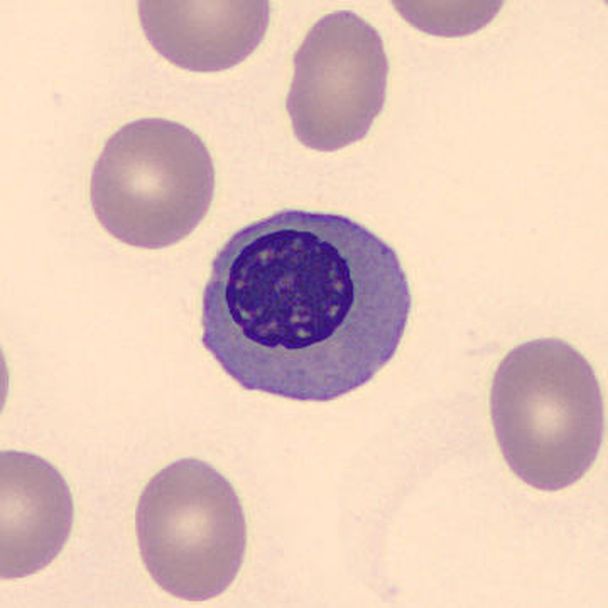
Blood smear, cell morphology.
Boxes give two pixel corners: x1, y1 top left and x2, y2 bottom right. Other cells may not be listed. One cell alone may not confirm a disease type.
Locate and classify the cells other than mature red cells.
Erythroblast: x1=201 y1=205 x2=413 y2=405